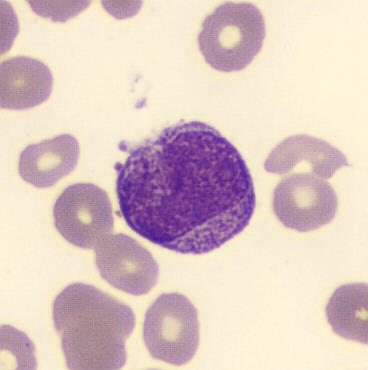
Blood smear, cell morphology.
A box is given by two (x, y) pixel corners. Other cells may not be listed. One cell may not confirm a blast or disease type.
Acute promyelocytic leukemia (AML-M3) cell: (113, 118)-(259, 259)